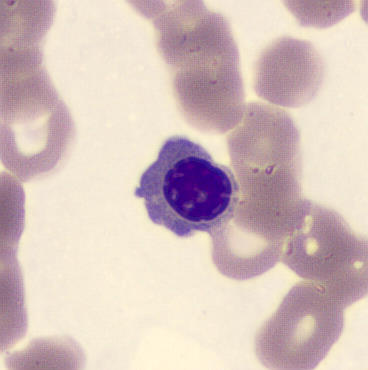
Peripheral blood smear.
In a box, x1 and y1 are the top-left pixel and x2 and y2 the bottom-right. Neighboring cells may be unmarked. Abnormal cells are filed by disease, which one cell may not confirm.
x1=134 y1=134 x2=236 y2=239: erythroblast